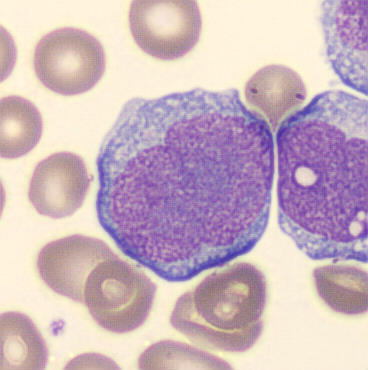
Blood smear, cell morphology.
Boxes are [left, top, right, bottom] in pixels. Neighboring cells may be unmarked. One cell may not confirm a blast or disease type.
Monoblast: [91, 83, 273, 283]
Monoblast: [287, 65, 368, 258]